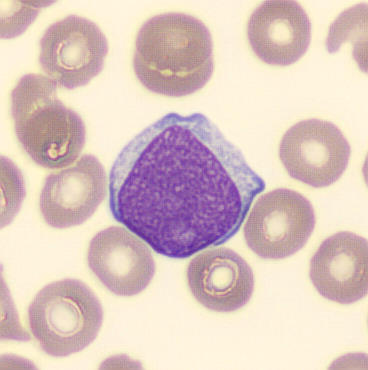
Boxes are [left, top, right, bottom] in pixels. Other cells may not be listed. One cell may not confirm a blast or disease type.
Peripheral blood smear.
Myeloblast: [105, 106, 265, 258]